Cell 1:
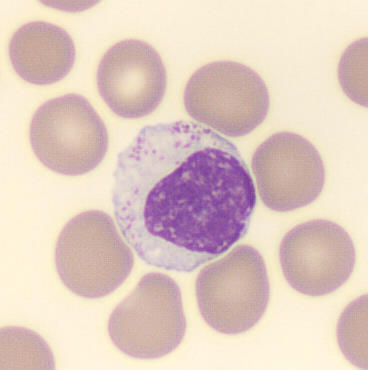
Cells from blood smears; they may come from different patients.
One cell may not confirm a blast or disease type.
Large granular lymphocyte.
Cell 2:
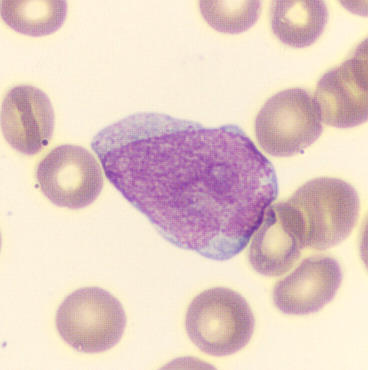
Acute promyelocytic leukemia (AML-M3) cell.
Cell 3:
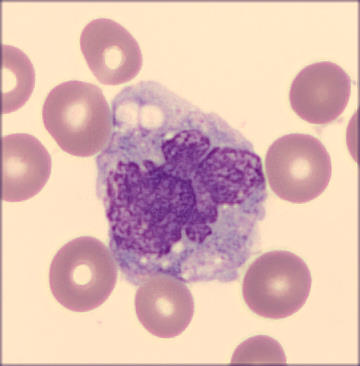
Monocyte.